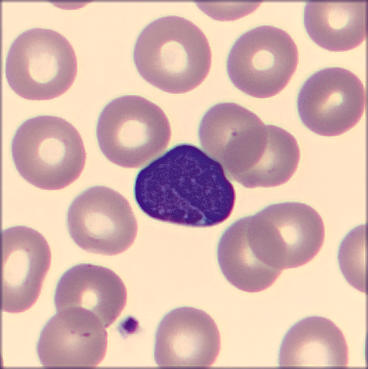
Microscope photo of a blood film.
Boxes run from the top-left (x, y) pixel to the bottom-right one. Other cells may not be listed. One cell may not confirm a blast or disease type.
Follicular lymphoma cell: (132, 142) to (236, 229)